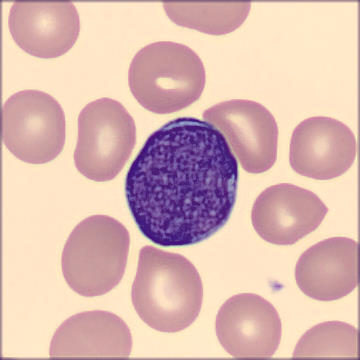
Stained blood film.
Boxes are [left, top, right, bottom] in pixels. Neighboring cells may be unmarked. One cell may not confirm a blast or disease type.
[124, 115, 240, 249]: undifferentiated blast